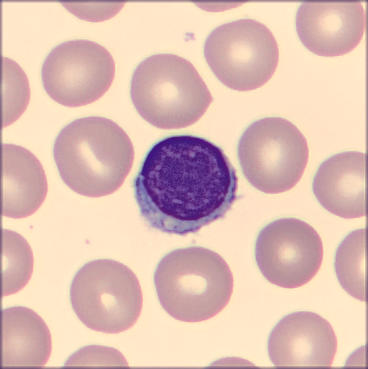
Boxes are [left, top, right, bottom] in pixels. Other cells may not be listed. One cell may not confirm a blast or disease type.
Peripheral blood smear.
Chronic lymphocytic leukemia cell: [132, 132, 238, 237]